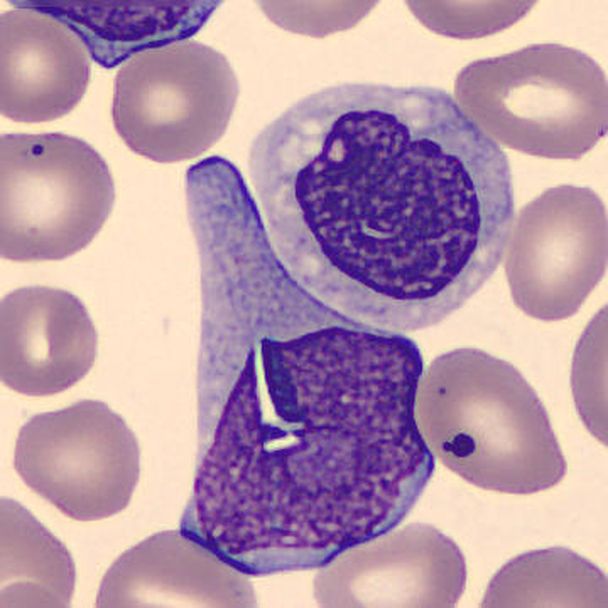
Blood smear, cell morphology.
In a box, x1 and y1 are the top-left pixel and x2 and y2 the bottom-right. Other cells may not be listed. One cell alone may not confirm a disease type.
x1=193 y1=320 x2=437 y2=608: myeloblast
x1=241 y1=56 x2=489 y2=292: monocyte